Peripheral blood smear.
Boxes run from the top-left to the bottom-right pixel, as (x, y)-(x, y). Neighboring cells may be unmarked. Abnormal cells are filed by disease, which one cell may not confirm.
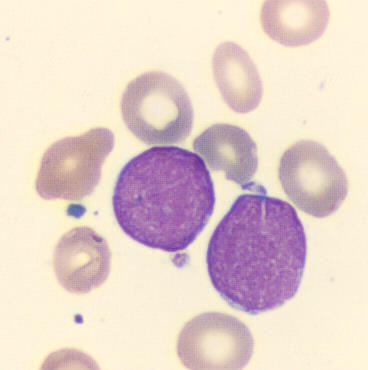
Lymphoblast: (112, 142)-(215, 251)
Lymphoblast: (204, 182)-(309, 315)